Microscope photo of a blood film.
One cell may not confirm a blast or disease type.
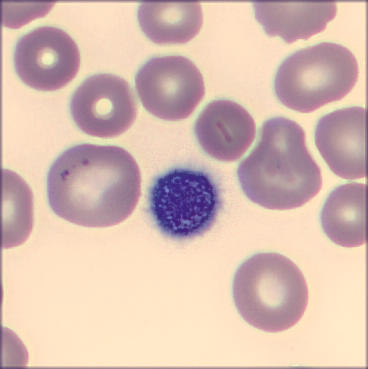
Classified as a giant platelet.